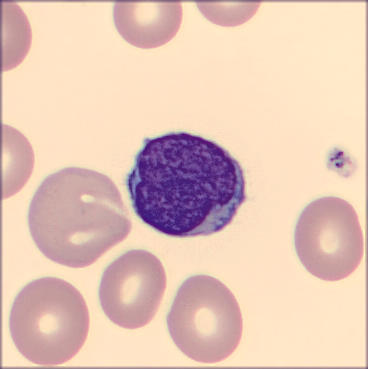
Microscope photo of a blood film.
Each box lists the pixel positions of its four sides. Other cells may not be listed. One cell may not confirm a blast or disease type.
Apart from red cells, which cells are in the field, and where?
Lymphoblast: left=126, top=128, right=246, bottom=240